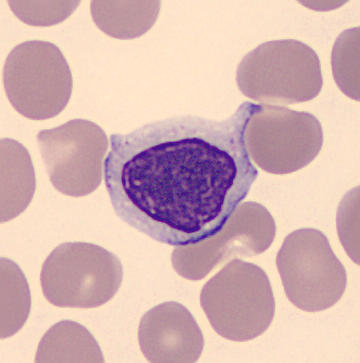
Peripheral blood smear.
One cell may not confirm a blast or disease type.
The cell is a large granular lymphocyte.